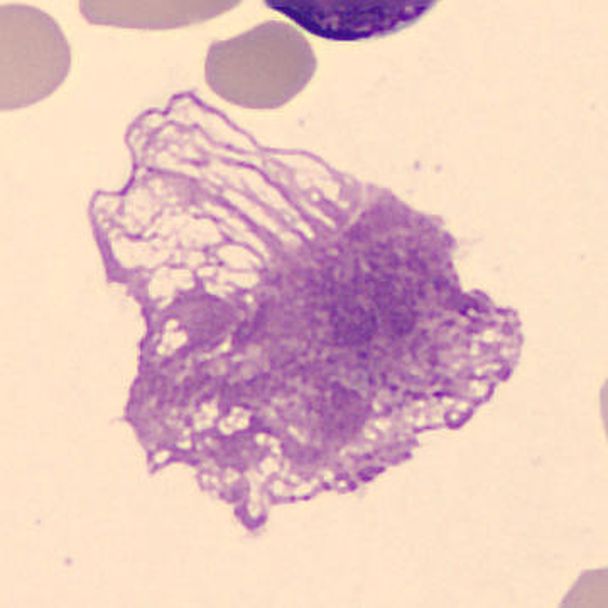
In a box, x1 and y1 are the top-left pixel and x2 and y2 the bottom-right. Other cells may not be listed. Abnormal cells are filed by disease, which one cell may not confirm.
Peripheral blood smear.
Lysed cell: x1=85 y1=89 x2=520 y2=542